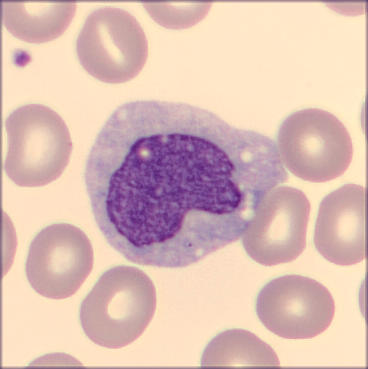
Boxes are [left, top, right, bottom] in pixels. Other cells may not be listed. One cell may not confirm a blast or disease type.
Microscope photo of a blood film.
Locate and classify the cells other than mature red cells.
Monocyte: [82, 97, 277, 270]